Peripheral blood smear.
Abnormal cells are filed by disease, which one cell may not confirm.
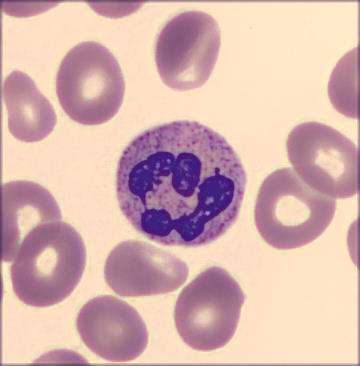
Classified as a neutrophil.